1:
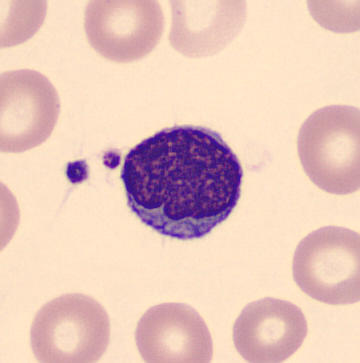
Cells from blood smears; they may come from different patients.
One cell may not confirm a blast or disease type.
Marginal zone lymphoma cell.
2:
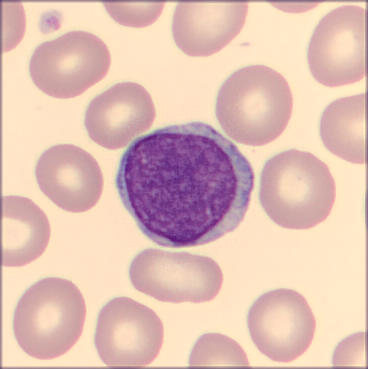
Hyperbasophilic/activated lymphocyte.
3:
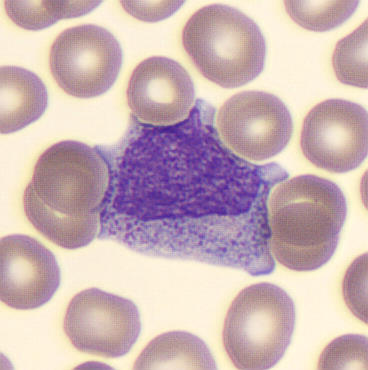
Myelocyte.